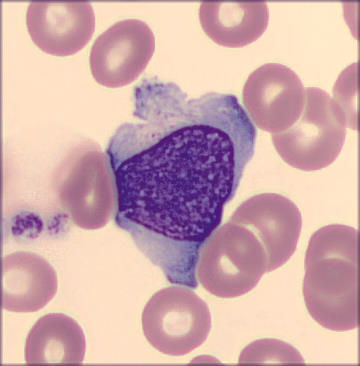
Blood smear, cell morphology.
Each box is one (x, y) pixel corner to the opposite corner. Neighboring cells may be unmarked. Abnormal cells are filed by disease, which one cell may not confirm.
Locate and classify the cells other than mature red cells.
Hyperbasophilic/activated lymphocyte: (106, 84) to (255, 287)